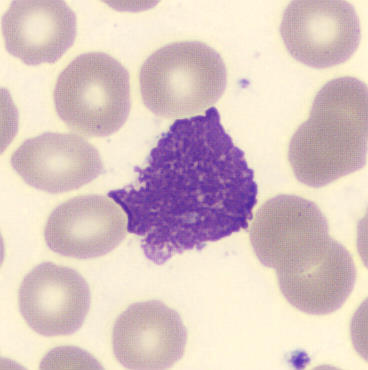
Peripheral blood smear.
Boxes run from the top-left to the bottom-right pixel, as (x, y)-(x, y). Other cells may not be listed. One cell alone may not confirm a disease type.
(109, 106)-(259, 265): lysed cell